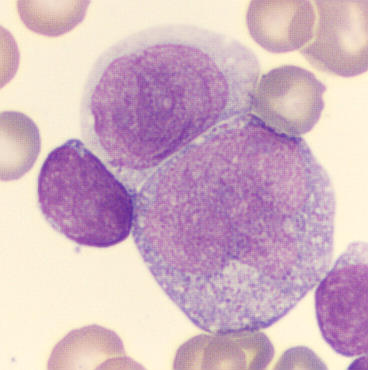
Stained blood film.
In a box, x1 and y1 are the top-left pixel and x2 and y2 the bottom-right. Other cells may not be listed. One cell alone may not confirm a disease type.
3 cells are marked: monoblast (2) and undifferentiated blast (1).
Undifferentiated blast: x1=22 y1=128 x2=145 y2=261
Monoblast: x1=89 y1=36 x2=220 y2=140
Monoblast: x1=129 y1=99 x2=333 y2=335